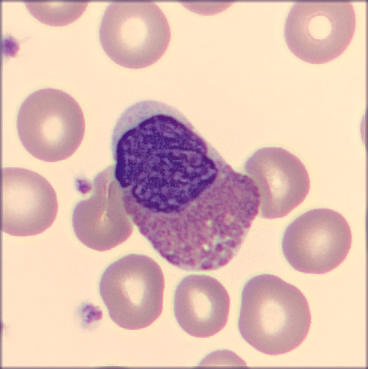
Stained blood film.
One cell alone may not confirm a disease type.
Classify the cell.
This is an eosinophil.